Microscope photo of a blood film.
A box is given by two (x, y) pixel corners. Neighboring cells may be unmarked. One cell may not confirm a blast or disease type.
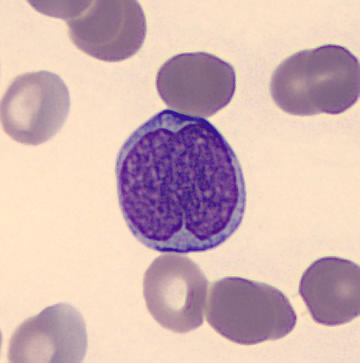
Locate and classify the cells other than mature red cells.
Lymphoblast: (112, 105)-(249, 254)